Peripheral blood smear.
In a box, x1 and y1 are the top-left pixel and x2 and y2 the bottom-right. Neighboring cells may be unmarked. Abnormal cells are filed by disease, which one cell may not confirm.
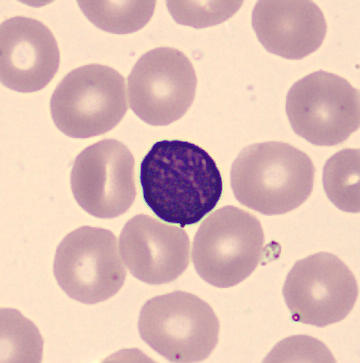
x1=137 y1=136 x2=222 y2=224: follicular lymphoma cell